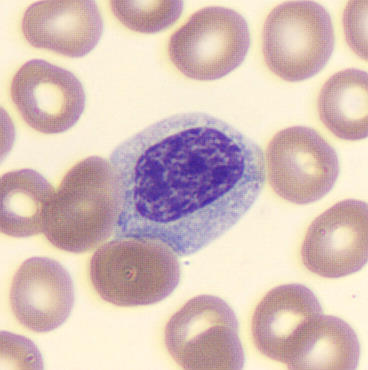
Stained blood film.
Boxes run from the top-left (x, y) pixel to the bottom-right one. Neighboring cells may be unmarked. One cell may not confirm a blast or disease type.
(108, 105) to (268, 257): myelocyte